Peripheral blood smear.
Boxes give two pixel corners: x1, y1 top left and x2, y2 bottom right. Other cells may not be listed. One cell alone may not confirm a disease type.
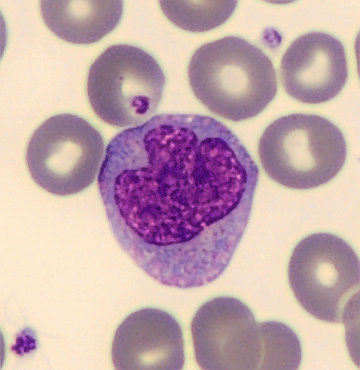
Monocyte: x1=95 y1=111 x2=260 y2=291